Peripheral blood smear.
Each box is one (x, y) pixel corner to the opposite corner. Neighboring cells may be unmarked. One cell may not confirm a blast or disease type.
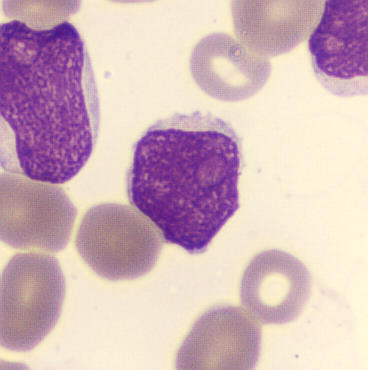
Myeloblast: (0, 6) to (117, 197)
Myeloblast: (125, 107) to (244, 253)